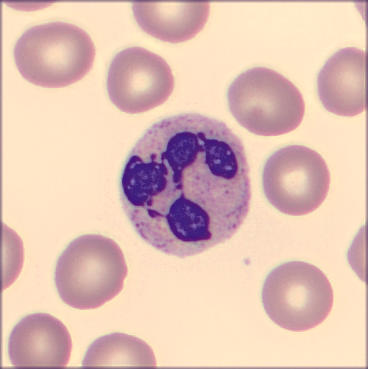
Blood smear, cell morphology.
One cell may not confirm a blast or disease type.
Neutrophil.